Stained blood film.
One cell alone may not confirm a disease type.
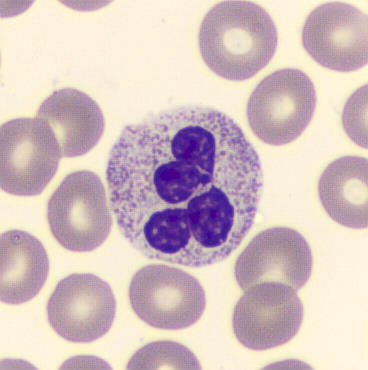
This is a neutrophil.